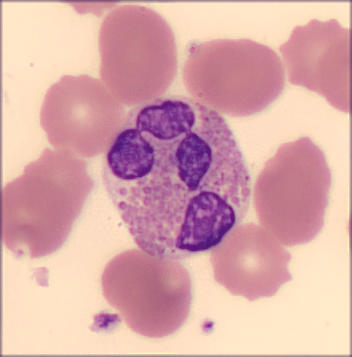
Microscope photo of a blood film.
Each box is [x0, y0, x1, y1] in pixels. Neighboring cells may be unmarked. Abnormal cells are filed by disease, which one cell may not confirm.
Eosinophil: [101, 95, 251, 257]